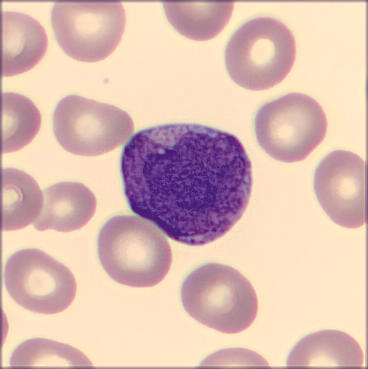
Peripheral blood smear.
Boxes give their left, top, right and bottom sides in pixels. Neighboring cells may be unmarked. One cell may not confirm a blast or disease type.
Acute promyelocytic leukemia (AML-M3) cell: left=118, top=119, right=254, bottom=247